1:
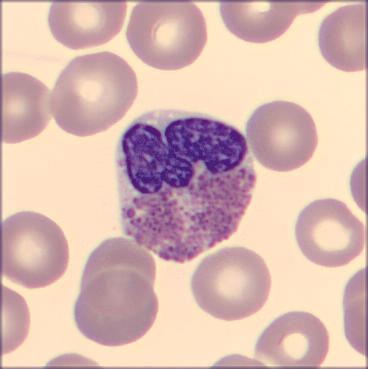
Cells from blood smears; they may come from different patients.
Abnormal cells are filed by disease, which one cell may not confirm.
Eosinophil.
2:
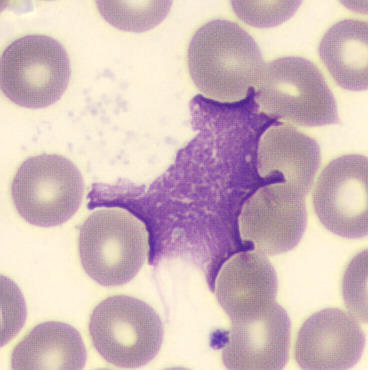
Lysed cell.
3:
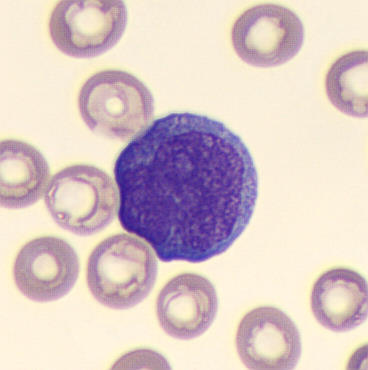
Acute promyelocytic leukemia (AML-M3) cell.
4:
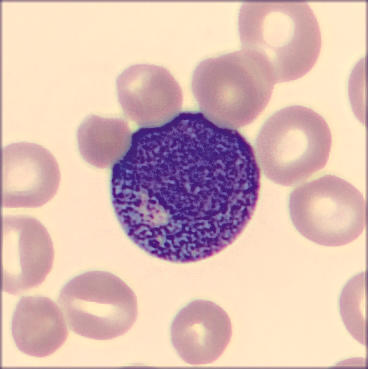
Myelocyte.
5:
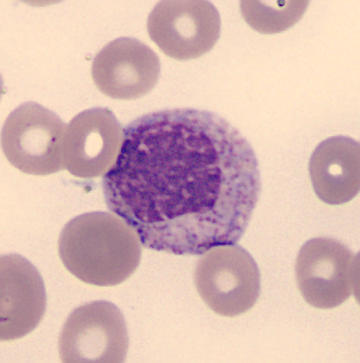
Myelocyte.
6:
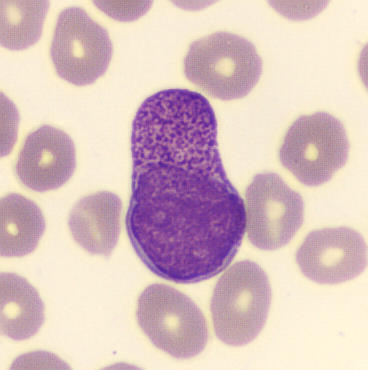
Acute promyelocytic leukemia (AML-M3) cell.
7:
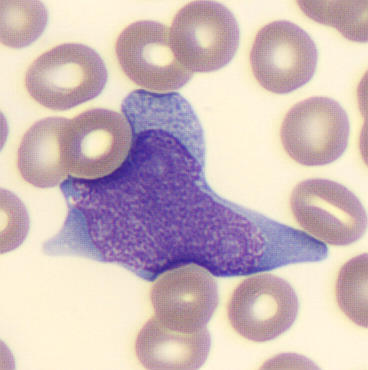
Undifferentiated blast.
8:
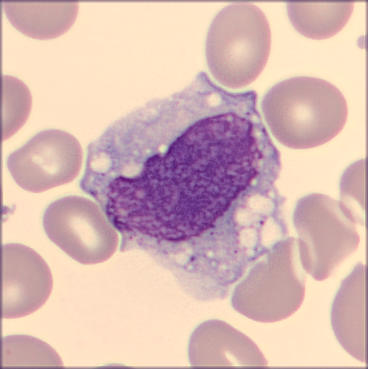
Monocyte.